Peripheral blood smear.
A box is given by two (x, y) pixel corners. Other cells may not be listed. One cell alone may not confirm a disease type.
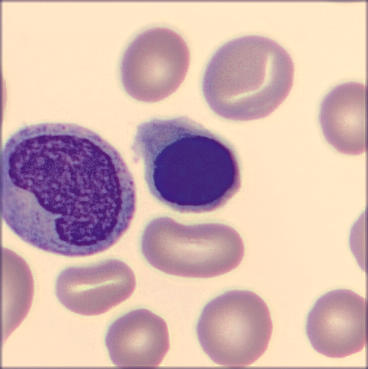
(0, 113)-(136, 270): monocyte
(133, 114)-(241, 215): erythroblast